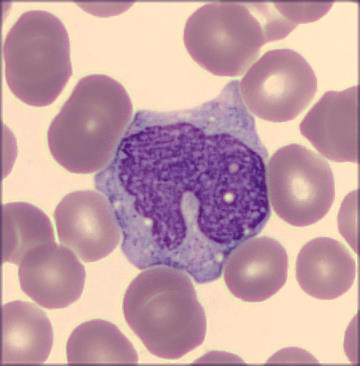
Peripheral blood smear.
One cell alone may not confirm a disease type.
Cell type: monocyte.